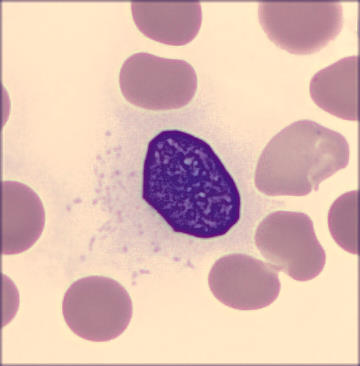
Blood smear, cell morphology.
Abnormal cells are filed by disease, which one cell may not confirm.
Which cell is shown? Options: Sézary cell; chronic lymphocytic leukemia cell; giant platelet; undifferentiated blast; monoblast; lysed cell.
This is a lysed cell.